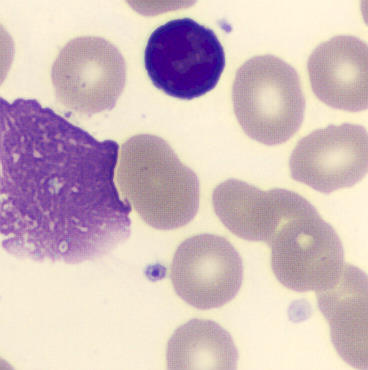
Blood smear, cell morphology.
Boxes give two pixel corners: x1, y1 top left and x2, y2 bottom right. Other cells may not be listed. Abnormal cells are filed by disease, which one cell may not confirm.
Lysed cell: x1=0 y1=89 x2=149 y2=260
Chronic lymphocytic leukemia cell: x1=141 y1=14 x2=226 y2=102